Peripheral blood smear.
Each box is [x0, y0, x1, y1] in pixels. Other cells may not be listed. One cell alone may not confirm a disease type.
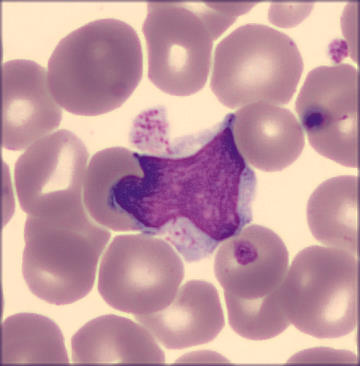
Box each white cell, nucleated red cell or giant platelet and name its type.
Large granular lymphocyte: [129, 120, 255, 262]